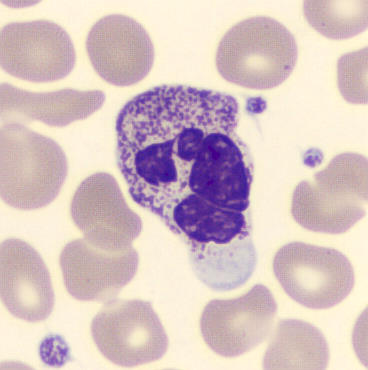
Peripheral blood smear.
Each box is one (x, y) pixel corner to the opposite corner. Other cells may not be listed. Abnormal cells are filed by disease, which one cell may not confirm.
Neutrophil: (114, 80) to (258, 294)